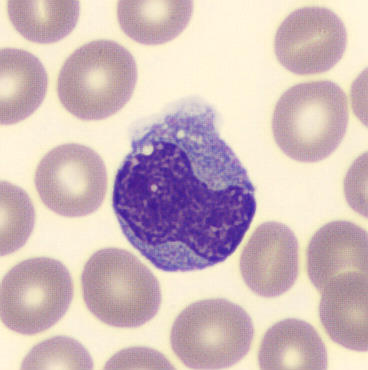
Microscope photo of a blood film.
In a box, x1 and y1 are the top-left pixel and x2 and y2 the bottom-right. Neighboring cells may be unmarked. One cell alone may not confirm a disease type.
x1=107 y1=100 x2=259 y2=276: monocyte